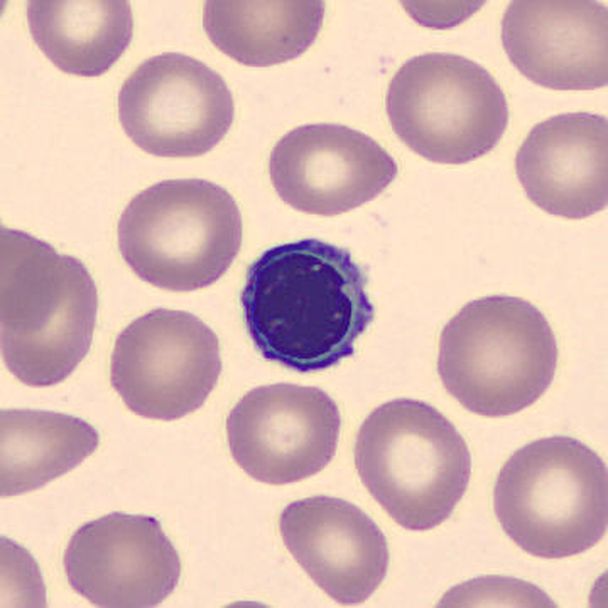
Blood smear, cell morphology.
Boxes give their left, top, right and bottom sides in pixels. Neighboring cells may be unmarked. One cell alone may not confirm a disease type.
Erythroblast: left=237, top=234, right=379, bottom=373